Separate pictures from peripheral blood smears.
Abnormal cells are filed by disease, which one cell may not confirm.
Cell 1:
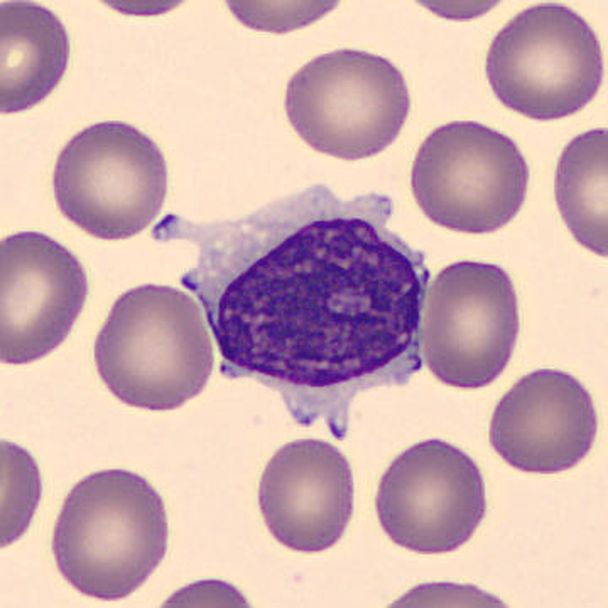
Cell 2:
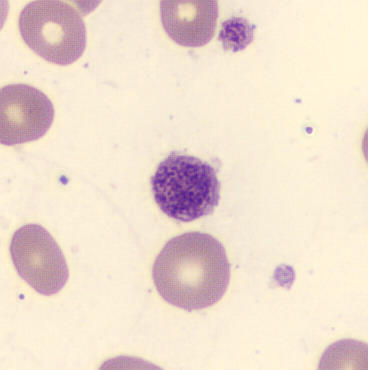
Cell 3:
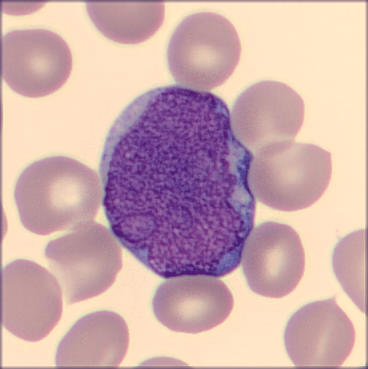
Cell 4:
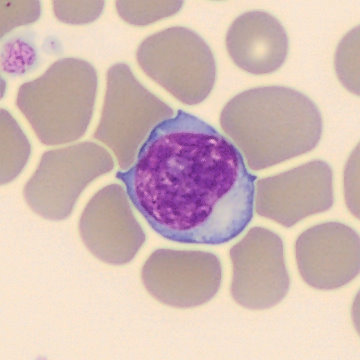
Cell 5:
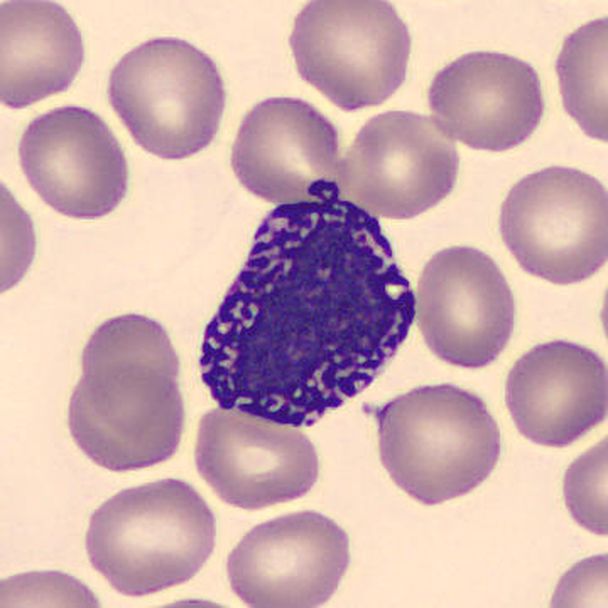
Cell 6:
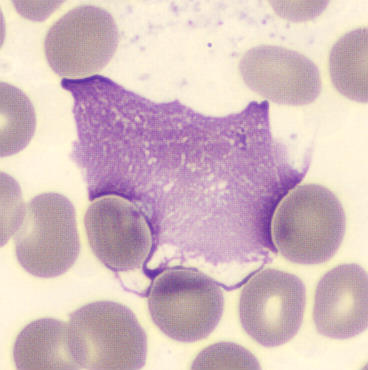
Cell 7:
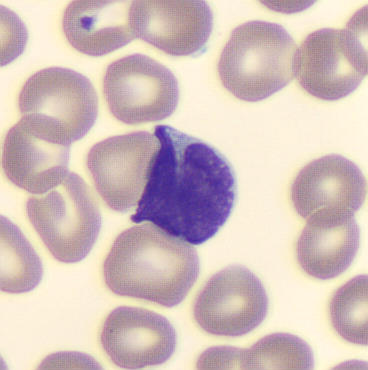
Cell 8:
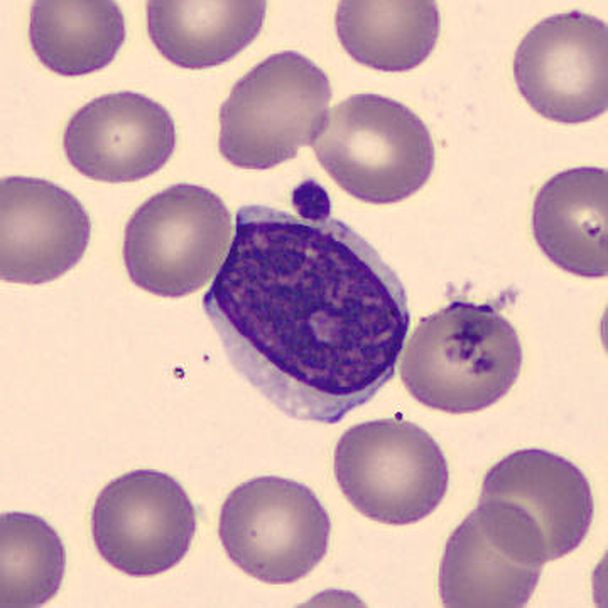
Cell 1: marginal zone lymphoma cell
Cell 2: giant platelet
Cell 3: myeloblast
Cell 4: hyperbasophilic/activated lymphocyte
Cell 5: basophil
Cell 6: lysed cell
Cell 7: follicular lymphoma cell
Cell 8: marginal zone lymphoma cell